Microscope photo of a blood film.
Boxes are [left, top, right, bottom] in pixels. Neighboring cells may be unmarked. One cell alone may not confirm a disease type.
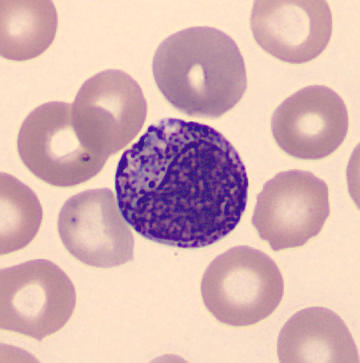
Myelocyte: [112, 116, 250, 251]